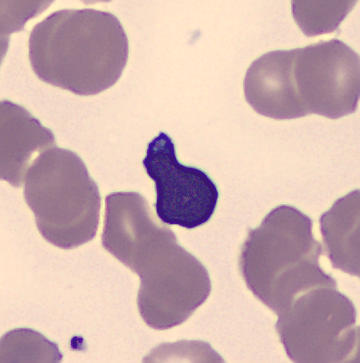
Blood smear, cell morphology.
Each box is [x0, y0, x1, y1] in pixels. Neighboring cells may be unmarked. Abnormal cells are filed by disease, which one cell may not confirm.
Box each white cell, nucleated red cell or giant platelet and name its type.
Sézary cell: [143, 131, 219, 230]